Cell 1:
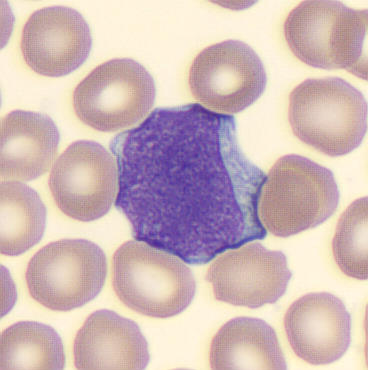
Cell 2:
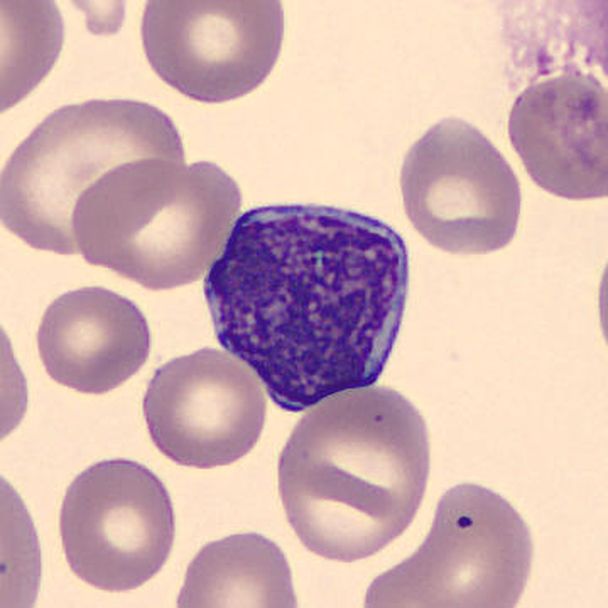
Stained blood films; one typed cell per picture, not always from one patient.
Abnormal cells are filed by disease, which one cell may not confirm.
Cell 1: mantle cell lymphoma cell
Cell 2: monoblast